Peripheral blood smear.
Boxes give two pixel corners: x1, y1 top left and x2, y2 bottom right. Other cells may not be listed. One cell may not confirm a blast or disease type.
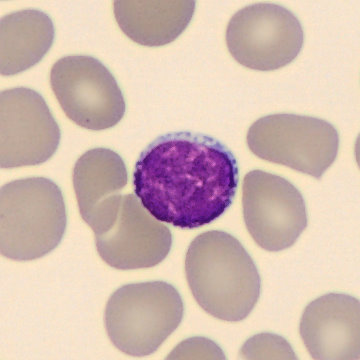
Chronic lymphocytic leukemia cell: x1=130 y1=125 x2=241 y2=230